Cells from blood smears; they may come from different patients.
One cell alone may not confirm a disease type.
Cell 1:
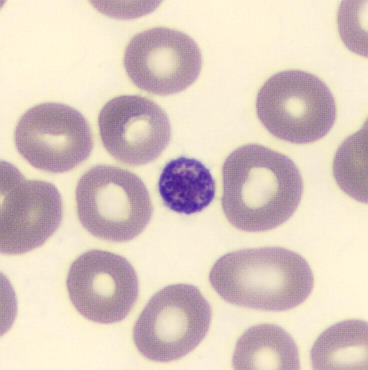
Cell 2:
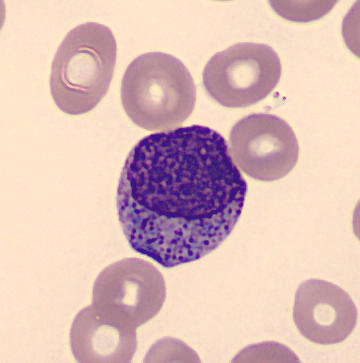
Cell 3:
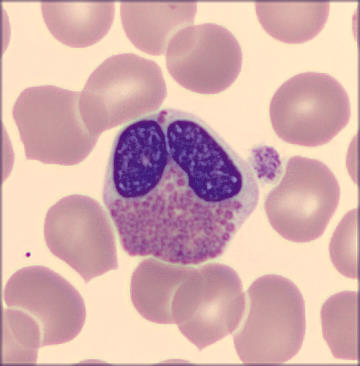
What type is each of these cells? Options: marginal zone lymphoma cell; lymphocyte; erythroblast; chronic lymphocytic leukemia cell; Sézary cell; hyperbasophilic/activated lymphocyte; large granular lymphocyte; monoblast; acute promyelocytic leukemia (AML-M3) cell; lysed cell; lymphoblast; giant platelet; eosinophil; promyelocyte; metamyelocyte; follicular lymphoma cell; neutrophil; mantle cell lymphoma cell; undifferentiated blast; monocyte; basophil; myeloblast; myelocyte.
Cell 1: giant platelet
Cell 2: myelocyte
Cell 3: eosinophil